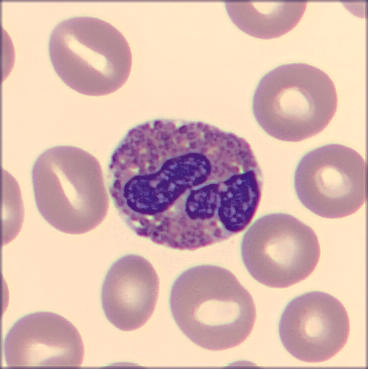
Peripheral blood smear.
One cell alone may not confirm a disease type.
The cell is an eosinophil.